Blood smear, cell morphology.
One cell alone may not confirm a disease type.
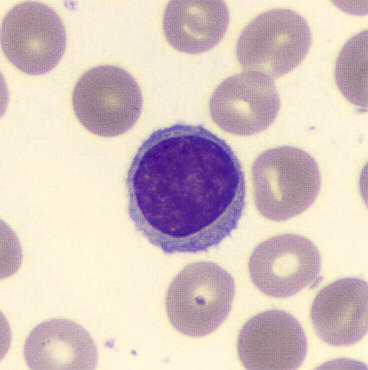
Lymphocyte.